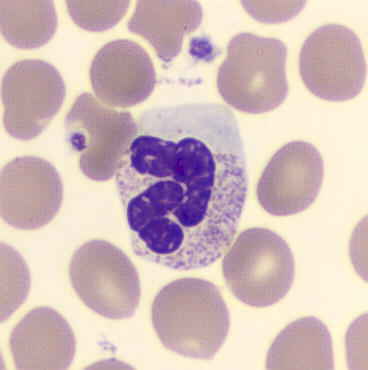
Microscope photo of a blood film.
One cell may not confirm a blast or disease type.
Cell type: neutrophil.